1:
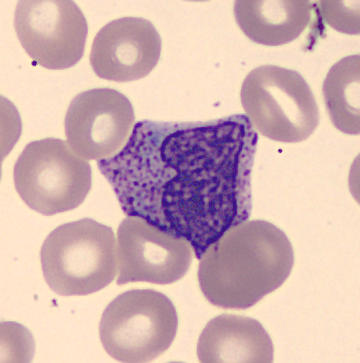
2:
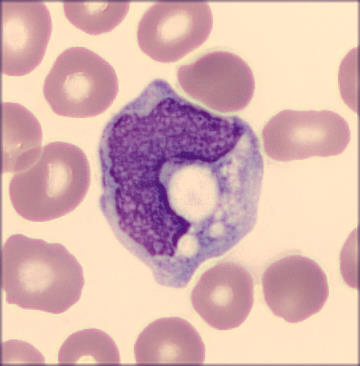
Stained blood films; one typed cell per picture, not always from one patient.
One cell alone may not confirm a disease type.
1: metamyelocyte
2: monocyte